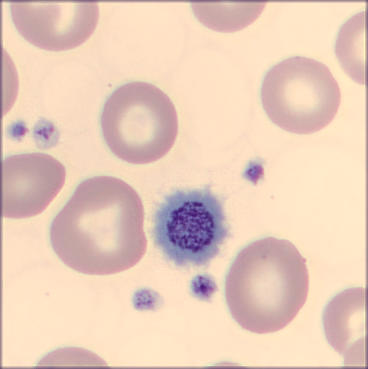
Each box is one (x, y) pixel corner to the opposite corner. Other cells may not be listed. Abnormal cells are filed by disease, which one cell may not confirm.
Blood smear, cell morphology.
Giant platelet: (151, 191) to (229, 266)